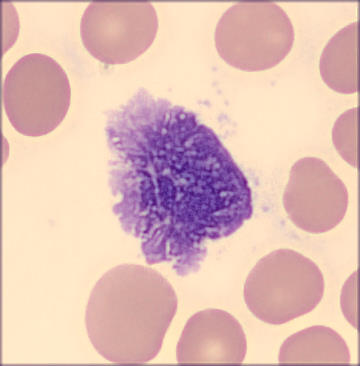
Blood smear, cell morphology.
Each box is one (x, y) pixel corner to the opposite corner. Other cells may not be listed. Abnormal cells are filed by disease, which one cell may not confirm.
(100, 91) to (254, 277): lysed cell